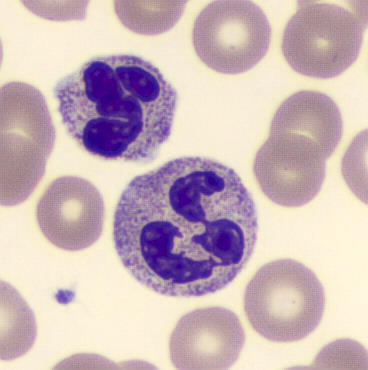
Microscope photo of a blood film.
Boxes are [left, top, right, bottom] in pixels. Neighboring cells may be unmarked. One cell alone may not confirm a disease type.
Neutrophil: [55, 48, 179, 165]
Neutrophil: [110, 154, 261, 300]